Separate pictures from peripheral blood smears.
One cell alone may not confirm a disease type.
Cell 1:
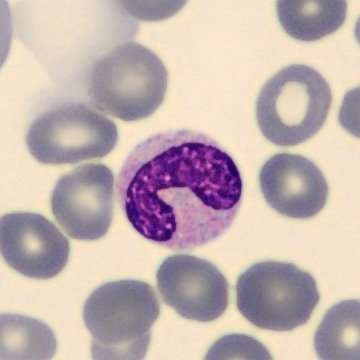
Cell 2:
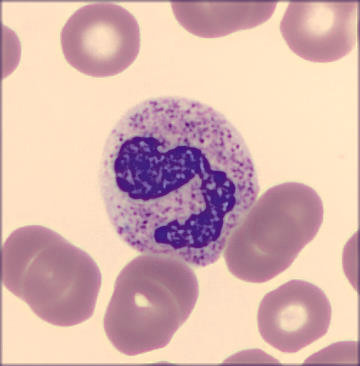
Cell 1: neutrophil
Cell 2: neutrophil